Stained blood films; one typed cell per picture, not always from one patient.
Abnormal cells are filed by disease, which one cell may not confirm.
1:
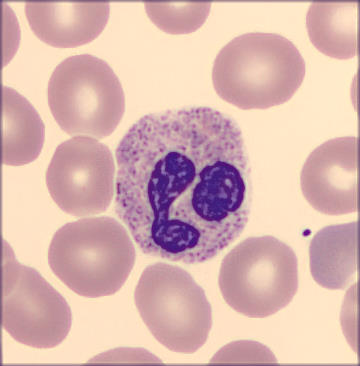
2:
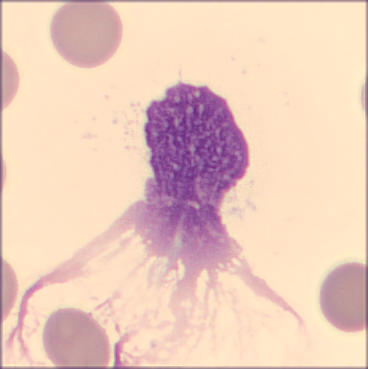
1: neutrophil
2: lysed cell